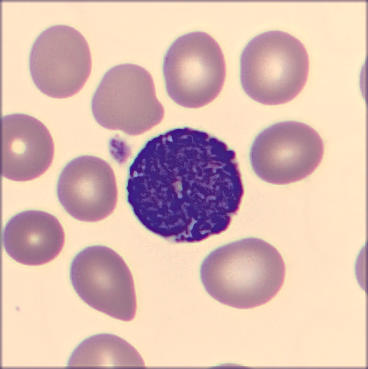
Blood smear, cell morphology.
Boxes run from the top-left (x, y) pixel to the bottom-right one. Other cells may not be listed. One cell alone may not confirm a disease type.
Basophil: (125, 125) to (244, 244)